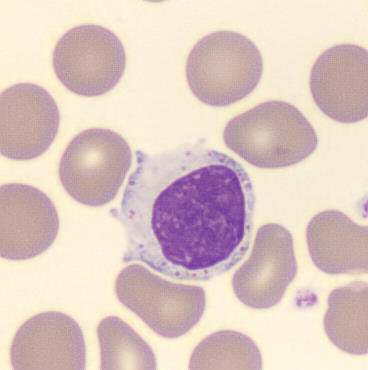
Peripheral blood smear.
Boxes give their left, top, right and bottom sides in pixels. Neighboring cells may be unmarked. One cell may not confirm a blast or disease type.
Large granular lymphocyte: left=117, top=141, right=257, bottom=283